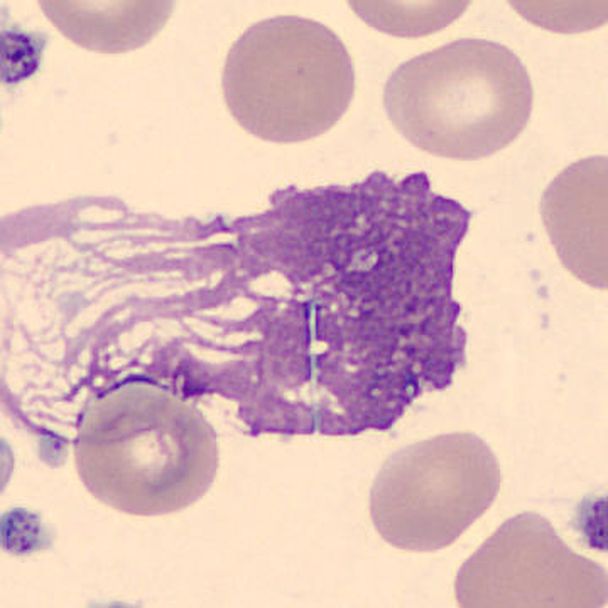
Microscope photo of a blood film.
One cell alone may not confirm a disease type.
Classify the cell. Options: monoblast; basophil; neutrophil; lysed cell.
Lysed cell.